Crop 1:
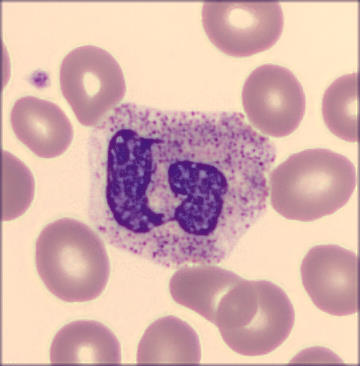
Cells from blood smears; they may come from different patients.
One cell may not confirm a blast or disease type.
Neutrophil.
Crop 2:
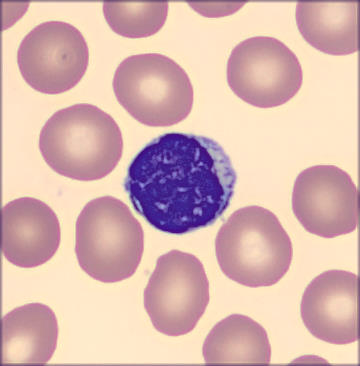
Follicular lymphoma cell.
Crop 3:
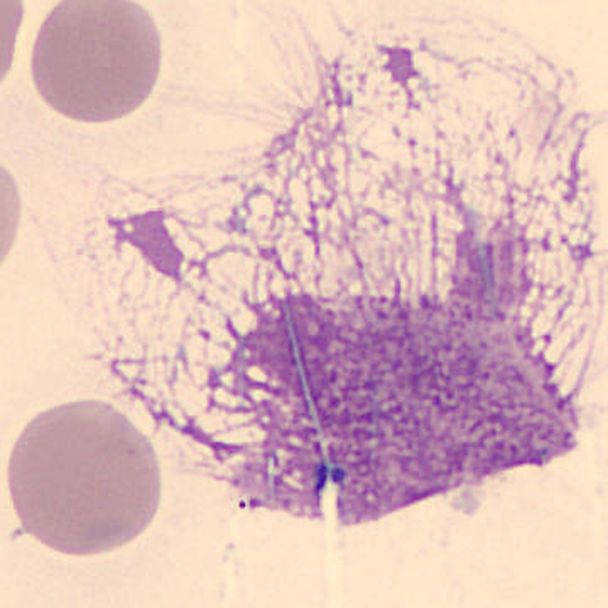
Lysed cell.
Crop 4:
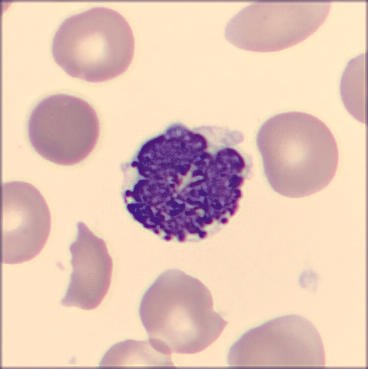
Basophil.
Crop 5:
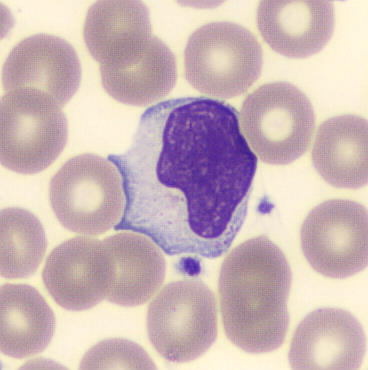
Hyperbasophilic/activated lymphocyte.
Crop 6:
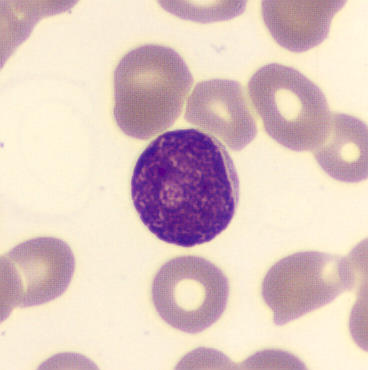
Myeloblast.
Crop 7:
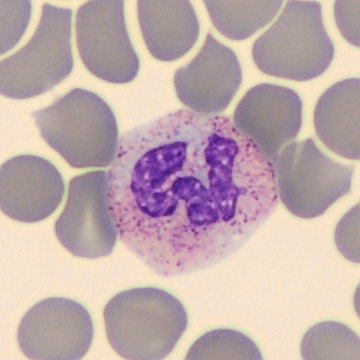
Neutrophil.
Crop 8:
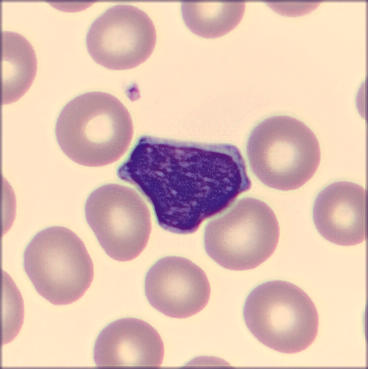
Chronic lymphocytic leukemia cell.